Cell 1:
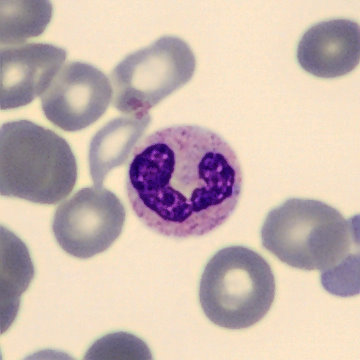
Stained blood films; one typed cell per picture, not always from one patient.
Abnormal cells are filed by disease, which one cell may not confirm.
Neutrophil.
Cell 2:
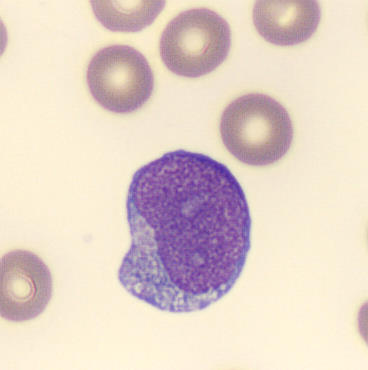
Undifferentiated blast.
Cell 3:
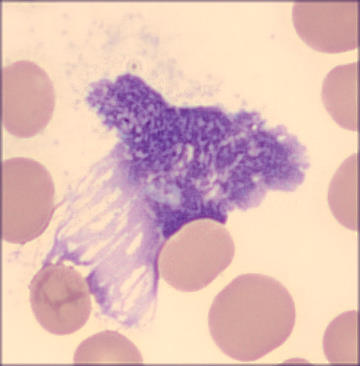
Lysed cell.
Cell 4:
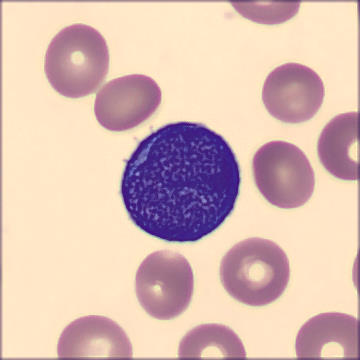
Acute promyelocytic leukemia (AML-M3) cell.